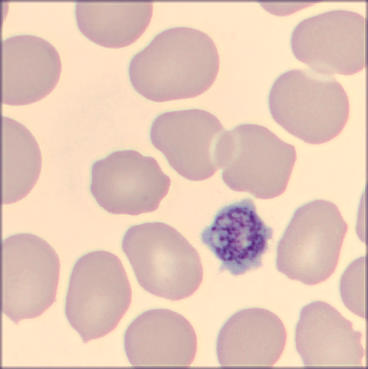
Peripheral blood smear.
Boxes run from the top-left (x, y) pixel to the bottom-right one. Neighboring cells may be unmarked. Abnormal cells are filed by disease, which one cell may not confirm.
Giant platelet: (199, 197) to (272, 276)